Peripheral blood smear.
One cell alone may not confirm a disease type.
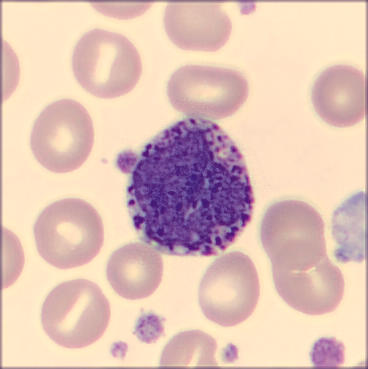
This is a basophil.